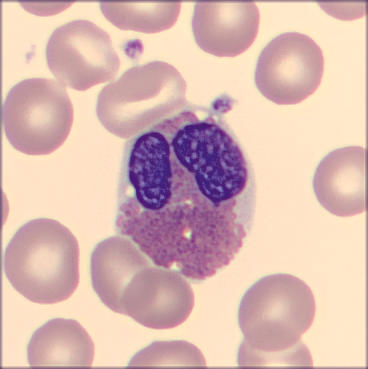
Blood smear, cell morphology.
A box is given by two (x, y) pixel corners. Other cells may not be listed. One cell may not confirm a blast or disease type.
(112, 103)-(257, 281): eosinophil